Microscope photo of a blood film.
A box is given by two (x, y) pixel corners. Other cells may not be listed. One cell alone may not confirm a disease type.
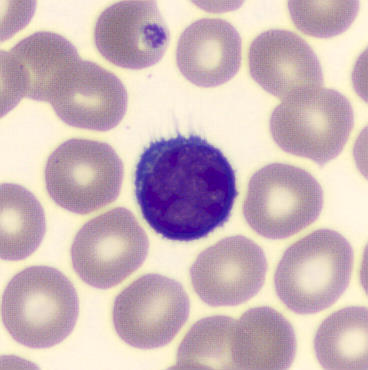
Lymphocyte: (132, 132)-(240, 242)